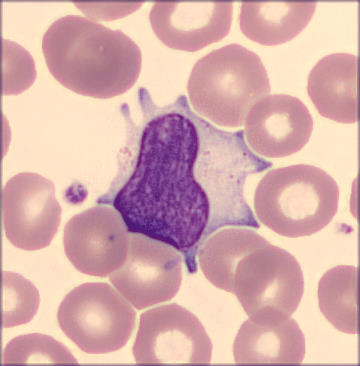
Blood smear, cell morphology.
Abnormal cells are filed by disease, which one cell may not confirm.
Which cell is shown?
Large granular lymphocyte.